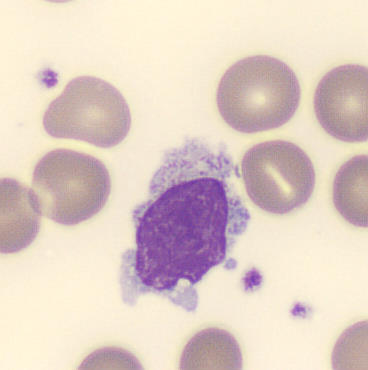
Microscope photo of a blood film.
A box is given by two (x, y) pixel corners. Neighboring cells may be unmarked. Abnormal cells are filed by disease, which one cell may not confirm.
(115, 139)-(249, 312): large granular lymphocyte